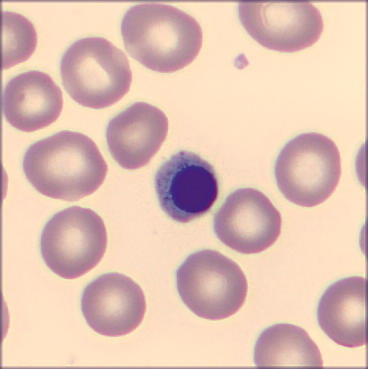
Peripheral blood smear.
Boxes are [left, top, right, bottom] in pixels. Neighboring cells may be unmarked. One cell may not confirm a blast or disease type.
Erythroblast: [152, 150, 222, 223]